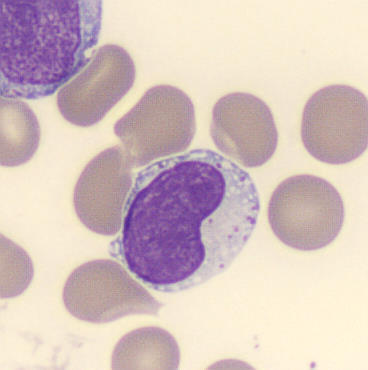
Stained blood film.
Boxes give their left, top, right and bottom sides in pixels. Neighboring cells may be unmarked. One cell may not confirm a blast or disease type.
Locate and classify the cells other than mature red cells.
Large granular lymphocyte: left=0, top=0, right=104, bottom=98
Large granular lymphocyte: left=118, top=144, right=261, bottom=295